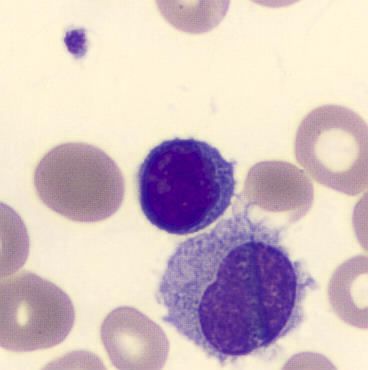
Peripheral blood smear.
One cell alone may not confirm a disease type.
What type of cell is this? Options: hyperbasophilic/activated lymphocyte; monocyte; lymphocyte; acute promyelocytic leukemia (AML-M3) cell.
This is a lymphocyte.